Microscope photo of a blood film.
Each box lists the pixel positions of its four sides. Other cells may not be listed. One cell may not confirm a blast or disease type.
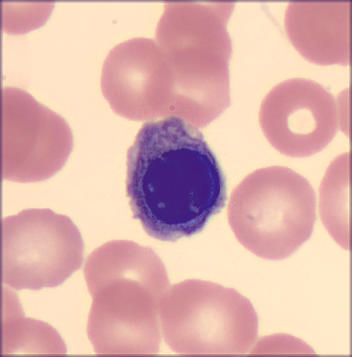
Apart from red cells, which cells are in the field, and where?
Erythroblast: left=125, top=118, right=226, bottom=241